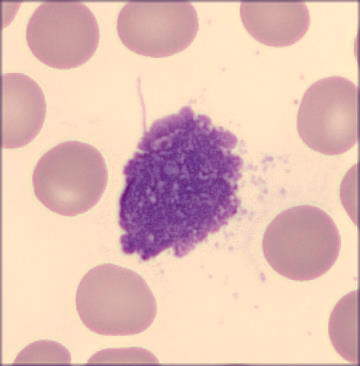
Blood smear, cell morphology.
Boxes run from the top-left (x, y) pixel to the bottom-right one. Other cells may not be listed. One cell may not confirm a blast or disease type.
(115, 109) to (245, 261): lysed cell